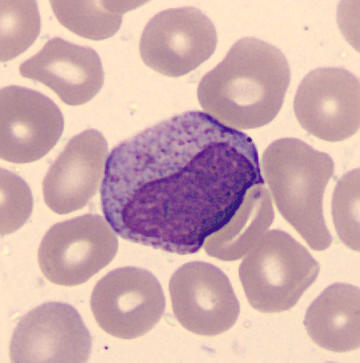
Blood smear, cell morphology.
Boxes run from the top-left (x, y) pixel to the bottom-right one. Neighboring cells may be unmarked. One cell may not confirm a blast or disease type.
(99, 110) to (273, 257): myelocyte